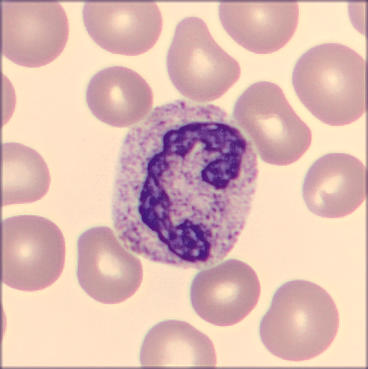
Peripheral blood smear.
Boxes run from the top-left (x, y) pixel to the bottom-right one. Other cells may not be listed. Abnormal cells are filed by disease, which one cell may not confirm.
(111, 99) to (259, 268): neutrophil